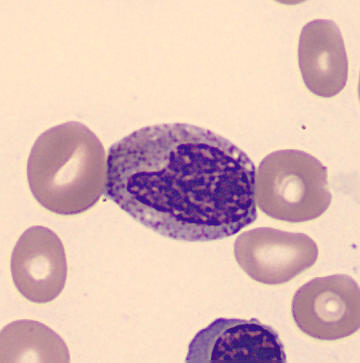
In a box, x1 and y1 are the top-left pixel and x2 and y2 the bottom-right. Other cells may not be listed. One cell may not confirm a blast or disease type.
Microscope photo of a blood film.
Metamyelocyte: x1=103 y1=118 x2=255 y2=244